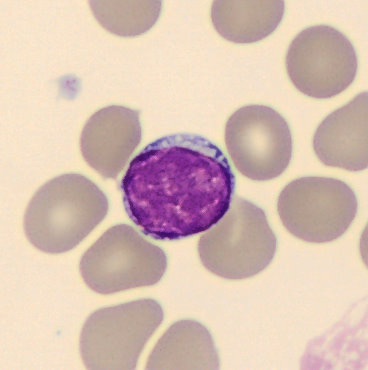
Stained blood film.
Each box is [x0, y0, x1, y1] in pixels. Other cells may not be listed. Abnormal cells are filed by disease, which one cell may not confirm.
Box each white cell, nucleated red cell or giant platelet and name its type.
Chronic lymphocytic leukemia cell: [120, 129, 236, 242]
Chronic lymphocytic leukemia cell: [297, 290, 366, 370]